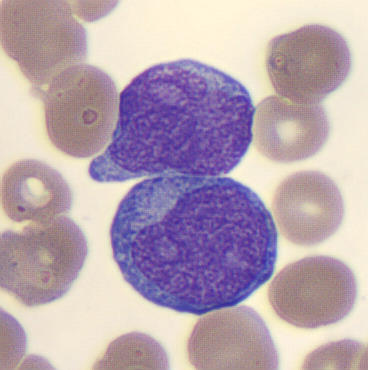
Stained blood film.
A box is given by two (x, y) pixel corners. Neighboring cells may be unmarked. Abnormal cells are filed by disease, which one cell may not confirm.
(90, 53)-(261, 189): myeloblast
(106, 166)-(283, 318): myeloblast